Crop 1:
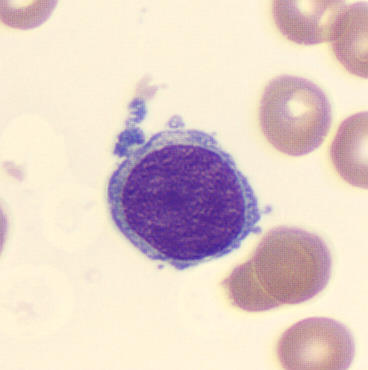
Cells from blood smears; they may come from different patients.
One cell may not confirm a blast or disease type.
Undifferentiated blast.
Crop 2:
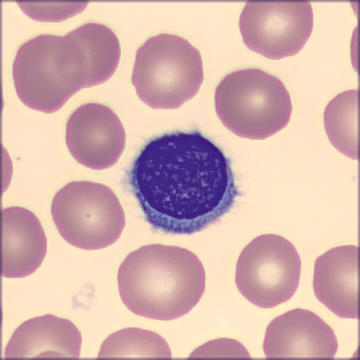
Chronic lymphocytic leukemia cell.
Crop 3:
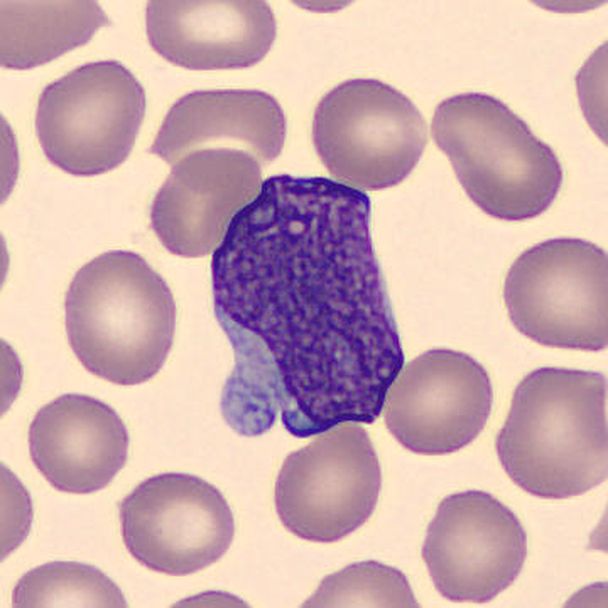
Myeloblast.